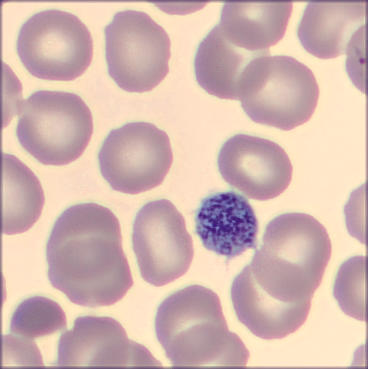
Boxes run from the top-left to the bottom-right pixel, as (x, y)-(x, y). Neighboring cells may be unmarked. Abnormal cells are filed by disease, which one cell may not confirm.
Stained blood film.
Giant platelet: (187, 181)-(264, 258)